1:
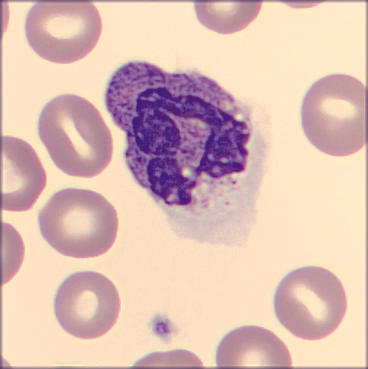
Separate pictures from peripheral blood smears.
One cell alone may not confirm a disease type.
Neutrophil.
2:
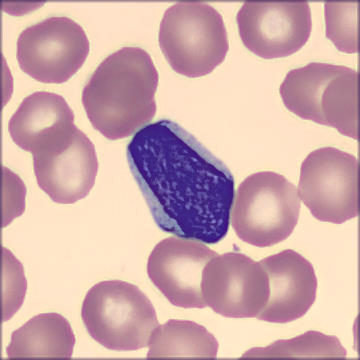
Chronic lymphocytic leukemia cell.